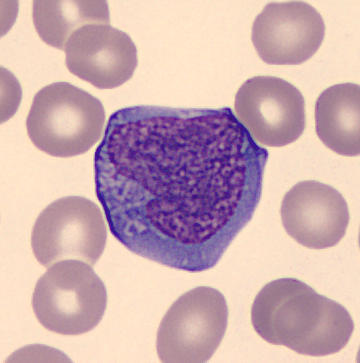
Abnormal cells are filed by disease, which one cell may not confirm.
Peripheral blood smear.
The cell is a hyperbasophilic/activated lymphocyte.